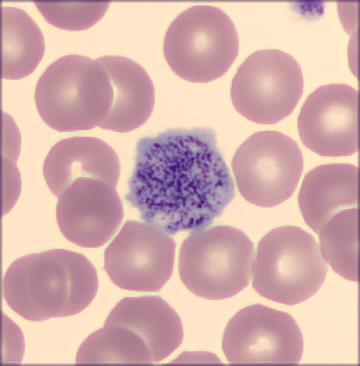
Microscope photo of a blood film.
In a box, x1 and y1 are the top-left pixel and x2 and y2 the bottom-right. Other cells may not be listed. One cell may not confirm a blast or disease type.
Giant platelet: x1=126 y1=125 x2=233 y2=235